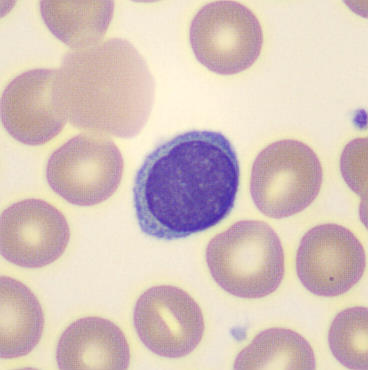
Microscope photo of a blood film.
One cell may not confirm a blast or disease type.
Classified as a chronic lymphocytic leukemia cell.